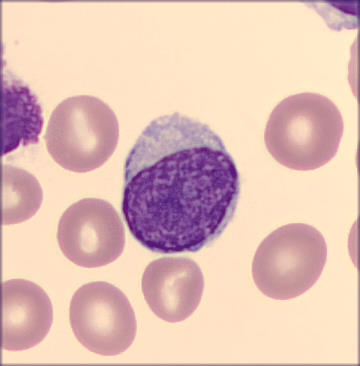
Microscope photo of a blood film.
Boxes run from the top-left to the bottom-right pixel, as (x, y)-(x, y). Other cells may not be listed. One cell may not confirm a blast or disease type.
(120, 114)-(242, 256): chronic lymphocytic leukemia cell